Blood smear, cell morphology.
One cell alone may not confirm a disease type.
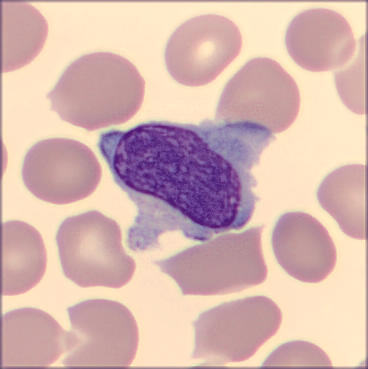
Cell type: hyperbasophilic/activated lymphocyte.